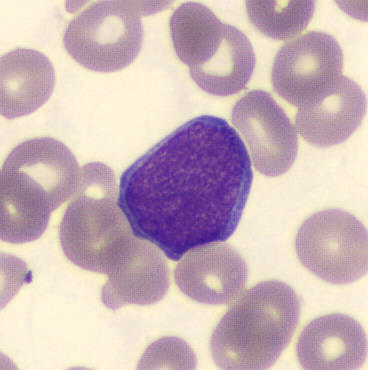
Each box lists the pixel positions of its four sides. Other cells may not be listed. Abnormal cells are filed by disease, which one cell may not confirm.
Peripheral blood smear.
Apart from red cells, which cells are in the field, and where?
Myeloblast: left=117, top=111, right=256, bottom=258